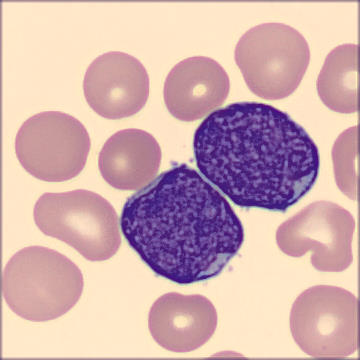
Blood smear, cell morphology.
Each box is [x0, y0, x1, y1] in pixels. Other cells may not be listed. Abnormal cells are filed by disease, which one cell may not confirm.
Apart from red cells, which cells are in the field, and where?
Undifferentiated blast: [121, 162, 244, 285]
Undifferentiated blast: [193, 98, 318, 213]